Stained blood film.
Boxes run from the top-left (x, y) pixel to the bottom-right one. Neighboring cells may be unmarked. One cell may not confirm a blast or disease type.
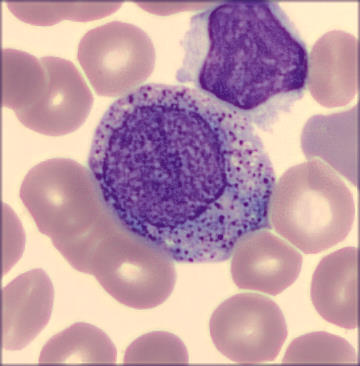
Myelocyte: (83, 82) to (276, 266)
Lymphocyte: (157, 0) to (309, 107)